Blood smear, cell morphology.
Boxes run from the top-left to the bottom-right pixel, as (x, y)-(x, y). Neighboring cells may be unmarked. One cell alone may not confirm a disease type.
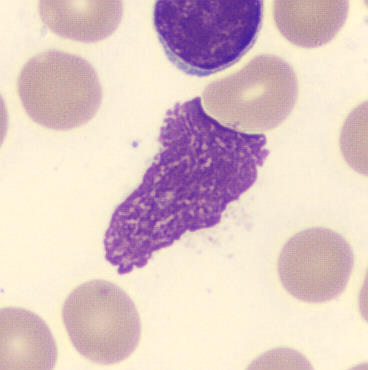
Lysed cell: (98, 98)-(269, 280)